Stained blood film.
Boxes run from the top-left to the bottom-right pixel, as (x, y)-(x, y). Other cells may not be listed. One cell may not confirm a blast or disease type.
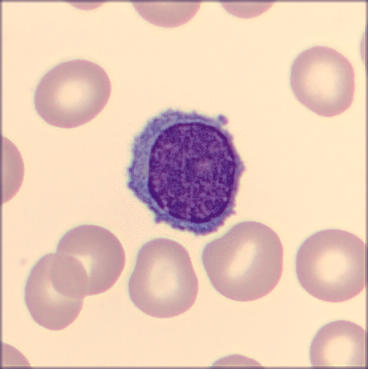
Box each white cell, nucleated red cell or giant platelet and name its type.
Marginal zone lymphoma cell: (125, 105)-(244, 237)